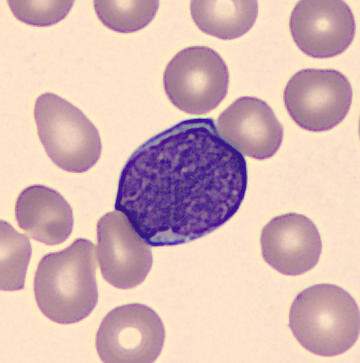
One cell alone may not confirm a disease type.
Microscope photo of a blood film.
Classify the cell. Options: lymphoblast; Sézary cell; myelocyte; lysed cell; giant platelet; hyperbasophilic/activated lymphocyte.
This is a lymphoblast.